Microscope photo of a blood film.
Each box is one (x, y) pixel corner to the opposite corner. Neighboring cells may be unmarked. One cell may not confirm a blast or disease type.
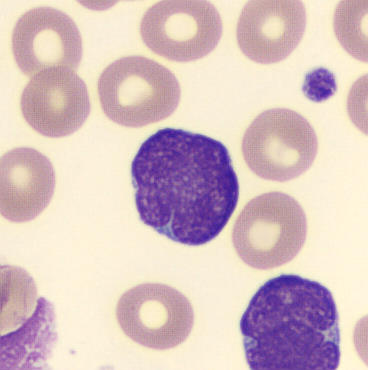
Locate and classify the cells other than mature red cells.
Mantle cell lymphoma cell: (129, 125) to (240, 248)
Mantle cell lymphoma cell: (237, 270) to (341, 370)